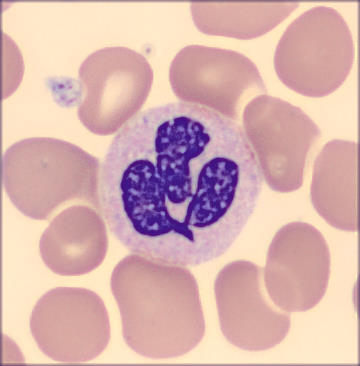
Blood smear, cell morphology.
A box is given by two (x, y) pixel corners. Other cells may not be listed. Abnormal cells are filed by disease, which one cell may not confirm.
(98, 99)-(263, 268): neutrophil